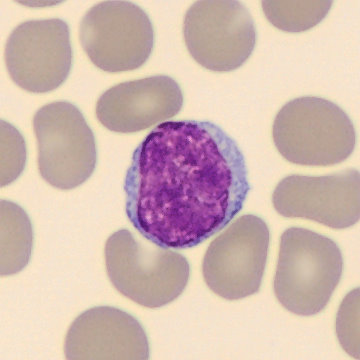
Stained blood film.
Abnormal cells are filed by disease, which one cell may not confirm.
Chronic lymphocytic leukemia cell.